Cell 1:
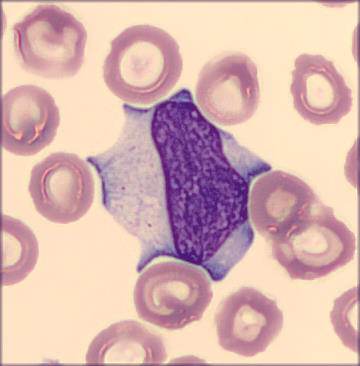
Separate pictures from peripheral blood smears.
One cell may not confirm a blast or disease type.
Hyperbasophilic/activated lymphocyte.
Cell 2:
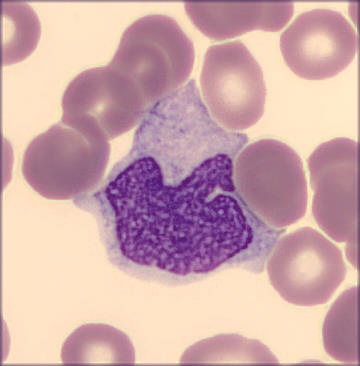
Monocyte.